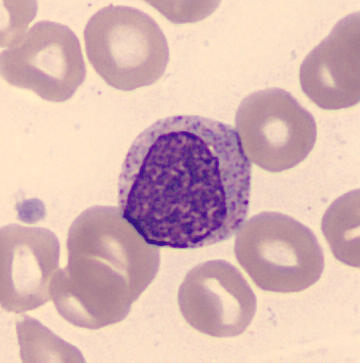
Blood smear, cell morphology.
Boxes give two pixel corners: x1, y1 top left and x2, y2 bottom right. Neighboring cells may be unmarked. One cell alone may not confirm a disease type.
x1=116 y1=112 x2=253 y2=251: myelocyte